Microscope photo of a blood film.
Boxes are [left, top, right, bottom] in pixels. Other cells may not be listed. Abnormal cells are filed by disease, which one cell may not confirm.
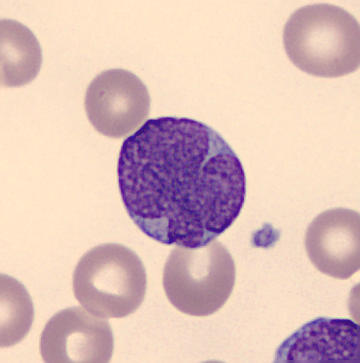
[114, 113, 248, 248]: myeloblast